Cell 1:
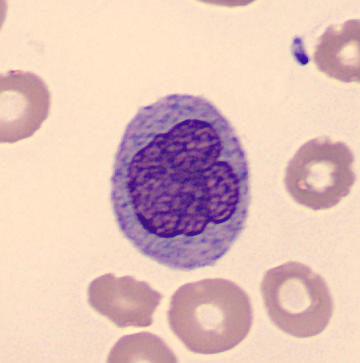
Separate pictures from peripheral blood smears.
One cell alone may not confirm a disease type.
Monoblast.
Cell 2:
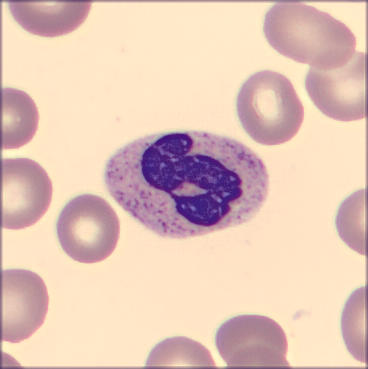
Neutrophil.
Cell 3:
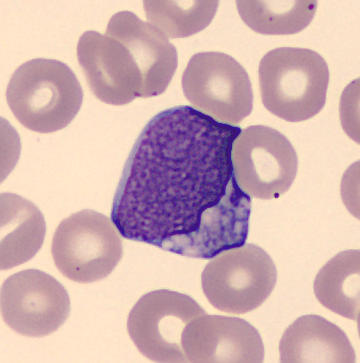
Myeloblast.